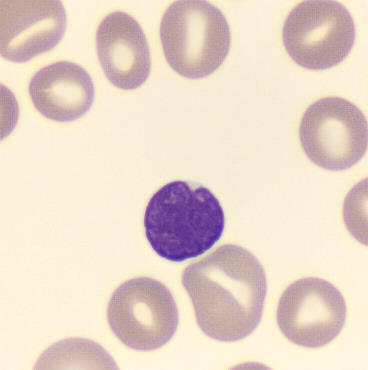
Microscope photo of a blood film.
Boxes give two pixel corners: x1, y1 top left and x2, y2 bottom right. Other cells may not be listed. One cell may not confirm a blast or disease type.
Follicular lymphoma cell: x1=141 y1=178 x2=225 y2=261